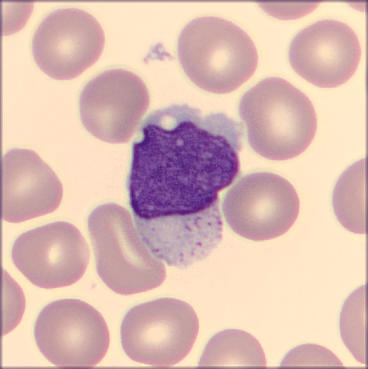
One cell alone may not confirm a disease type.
Peripheral blood smear.
Cell type: large granular lymphocyte.